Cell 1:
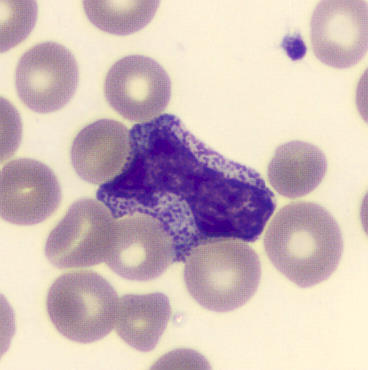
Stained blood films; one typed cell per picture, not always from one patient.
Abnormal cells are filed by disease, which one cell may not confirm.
Metamyelocyte.
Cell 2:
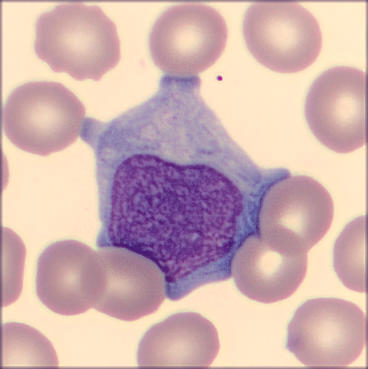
Hyperbasophilic/activated lymphocyte.
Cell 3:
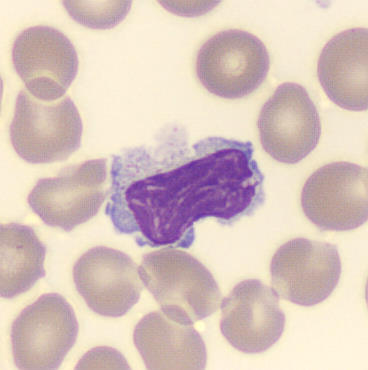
Large granular lymphocyte.
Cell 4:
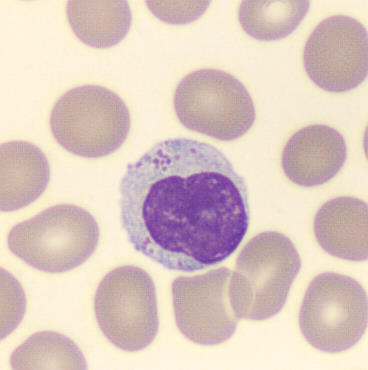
Large granular lymphocyte.
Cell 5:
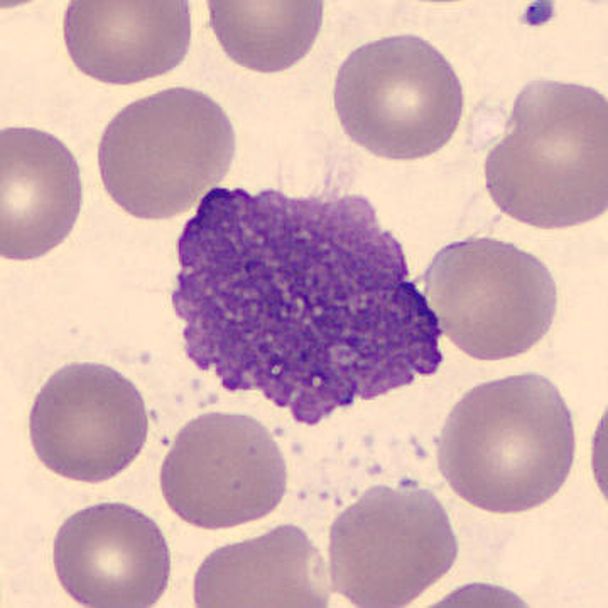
Lysed cell.
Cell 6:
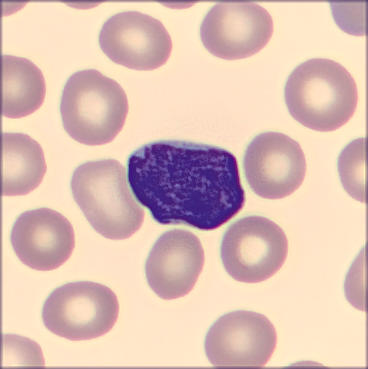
Chronic lymphocytic leukemia cell.
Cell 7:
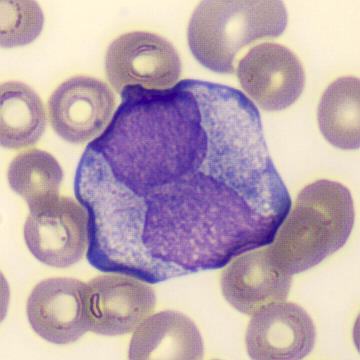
Acute promyelocytic leukemia (AML-M3) cell.
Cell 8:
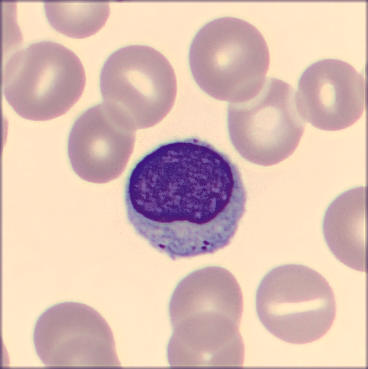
Large granular lymphocyte.